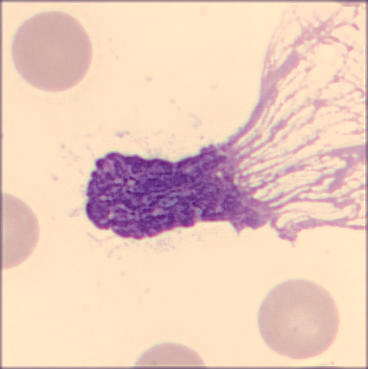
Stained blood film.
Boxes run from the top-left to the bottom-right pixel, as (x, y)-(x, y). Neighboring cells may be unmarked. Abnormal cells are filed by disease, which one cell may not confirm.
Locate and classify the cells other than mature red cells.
Lysed cell: (81, 143)-(260, 243)